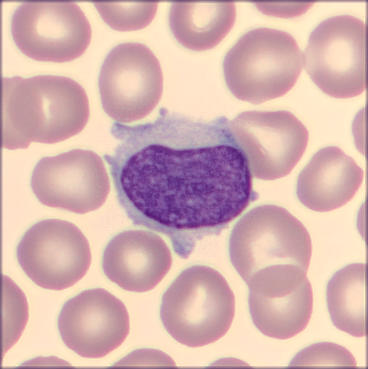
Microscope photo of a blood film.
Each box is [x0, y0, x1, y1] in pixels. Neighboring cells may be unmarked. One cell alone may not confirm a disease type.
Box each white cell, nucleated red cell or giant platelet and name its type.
Hyperbasophilic/activated lymphocyte: [108, 107, 253, 255]